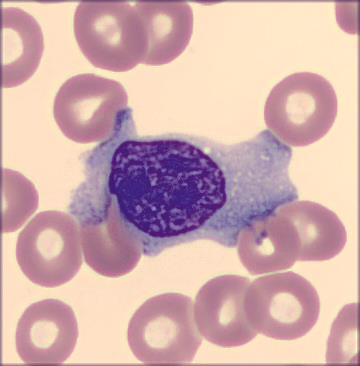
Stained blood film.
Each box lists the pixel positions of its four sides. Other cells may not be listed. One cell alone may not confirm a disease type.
Hyperbasophilic/activated lymphocyte: left=76, top=129, right=293, bottom=256